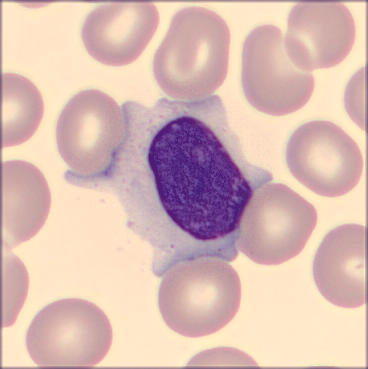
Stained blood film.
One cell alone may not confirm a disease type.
Classified as a large granular lymphocyte.